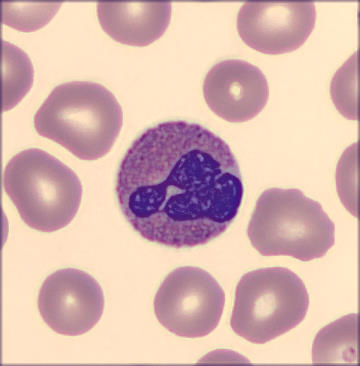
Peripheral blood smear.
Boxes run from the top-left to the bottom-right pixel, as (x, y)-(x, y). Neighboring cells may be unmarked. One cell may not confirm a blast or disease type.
Eosinophil: (113, 118)-(245, 250)